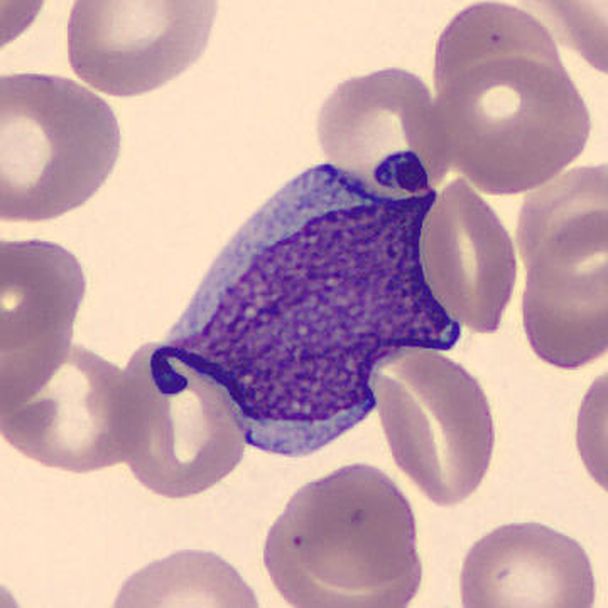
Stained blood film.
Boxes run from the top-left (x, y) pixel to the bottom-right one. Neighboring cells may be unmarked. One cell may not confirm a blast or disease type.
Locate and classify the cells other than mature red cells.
Myeloblast: (160, 159) to (461, 457)